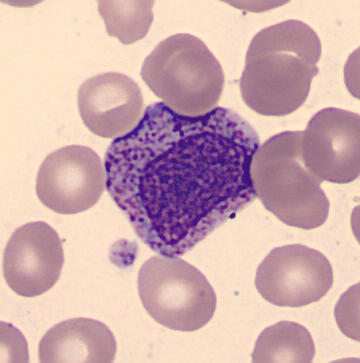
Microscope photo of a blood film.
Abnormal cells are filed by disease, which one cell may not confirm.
This is a myelocyte.